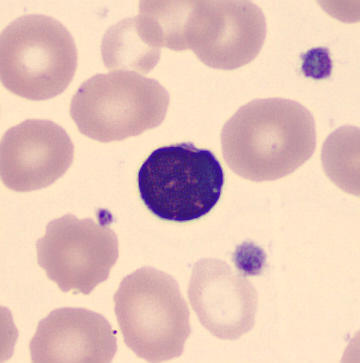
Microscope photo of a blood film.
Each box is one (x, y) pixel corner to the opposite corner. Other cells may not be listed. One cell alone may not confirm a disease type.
Chronic lymphocytic leukemia cell: (135, 138) to (224, 222)